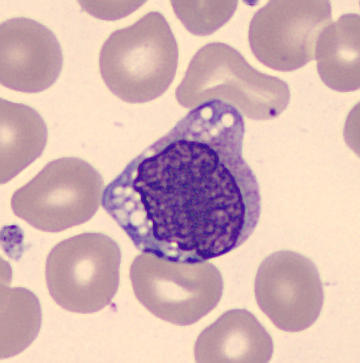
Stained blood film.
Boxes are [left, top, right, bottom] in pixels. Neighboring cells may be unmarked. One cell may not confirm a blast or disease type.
Monoblast: [101, 100, 263, 267]